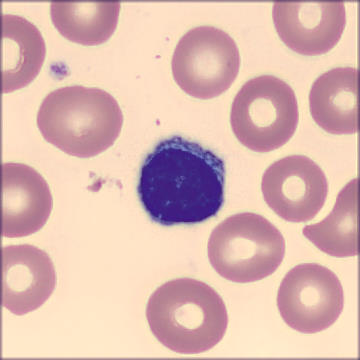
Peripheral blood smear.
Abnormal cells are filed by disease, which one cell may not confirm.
The cell is a chronic lymphocytic leukemia cell.